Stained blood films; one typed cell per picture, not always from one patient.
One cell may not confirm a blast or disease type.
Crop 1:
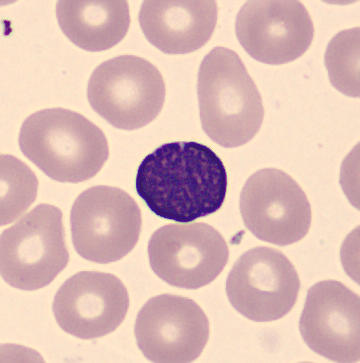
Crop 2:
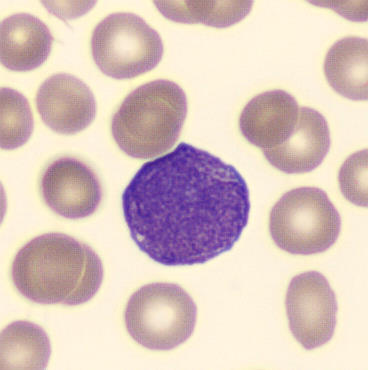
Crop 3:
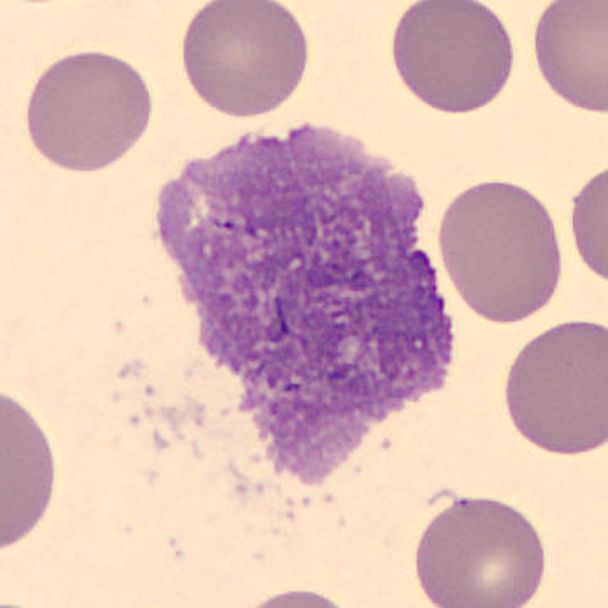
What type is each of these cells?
Crop 1: follicular lymphoma cell
Crop 2: acute promyelocytic leukemia (AML-M3) cell
Crop 3: lysed cell